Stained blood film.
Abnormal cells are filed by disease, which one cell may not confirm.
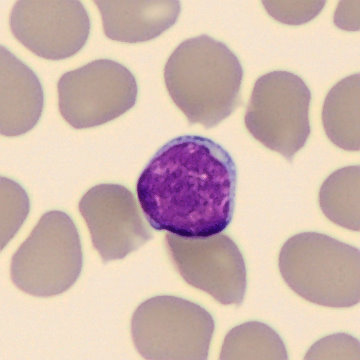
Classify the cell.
This is a chronic lymphocytic leukemia cell.